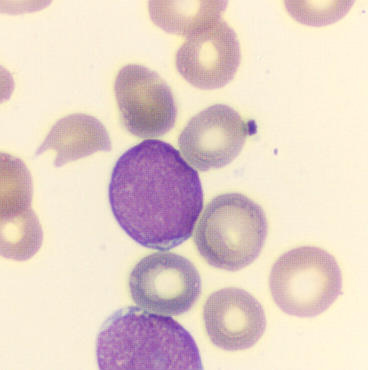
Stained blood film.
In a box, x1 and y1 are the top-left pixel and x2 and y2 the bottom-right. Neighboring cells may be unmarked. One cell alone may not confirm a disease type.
Lymphoblast: x1=81 y1=308 x2=185 y2=368
Lymphoblast: x1=107 y1=138 x2=204 y2=251